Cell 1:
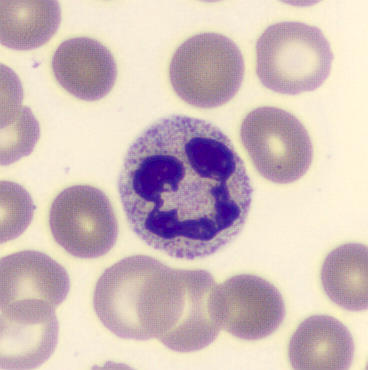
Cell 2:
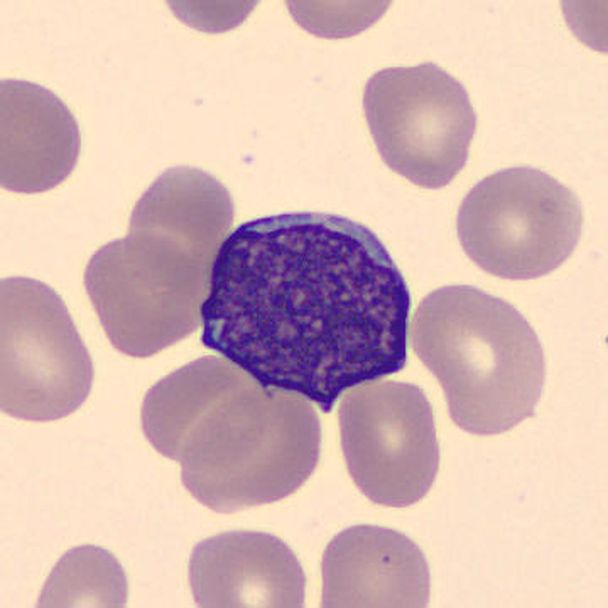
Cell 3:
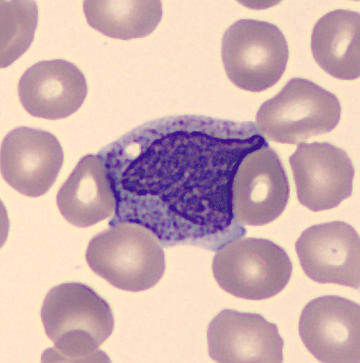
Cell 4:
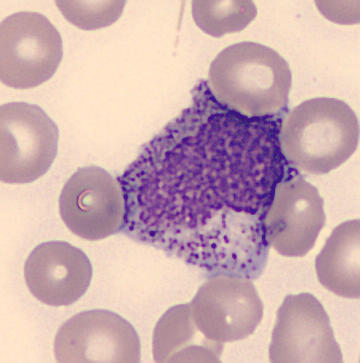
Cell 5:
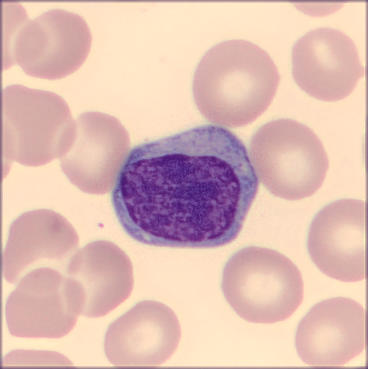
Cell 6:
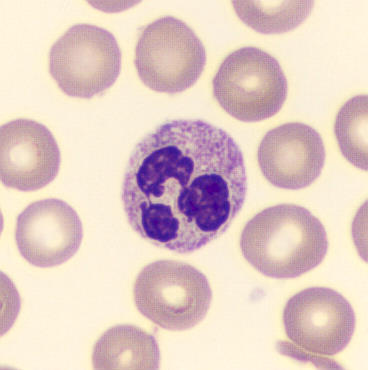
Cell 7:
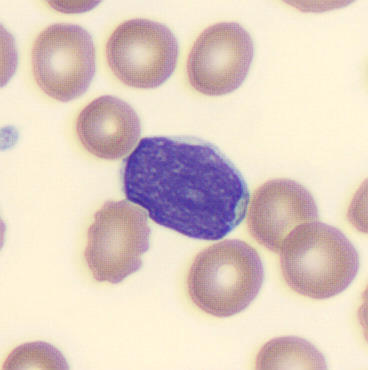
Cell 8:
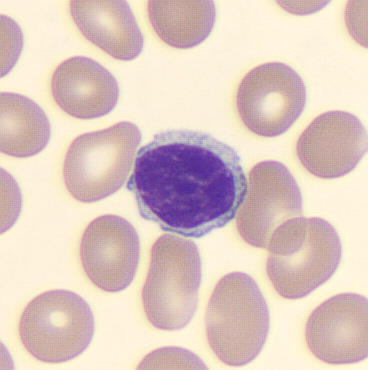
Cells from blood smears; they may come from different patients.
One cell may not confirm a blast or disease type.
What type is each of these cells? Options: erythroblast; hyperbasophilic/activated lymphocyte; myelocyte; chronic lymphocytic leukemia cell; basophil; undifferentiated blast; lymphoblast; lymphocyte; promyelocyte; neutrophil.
Cell 1: neutrophil
Cell 2: undifferentiated blast
Cell 3: myelocyte
Cell 4: promyelocyte
Cell 5: lymphocyte
Cell 6: neutrophil
Cell 7: lymphoblast
Cell 8: chronic lymphocytic leukemia cell